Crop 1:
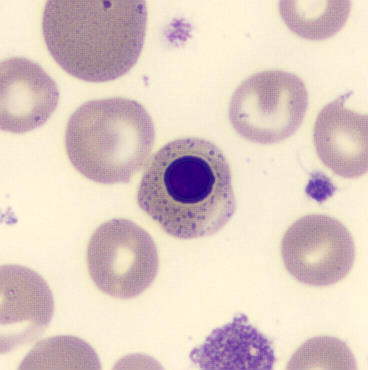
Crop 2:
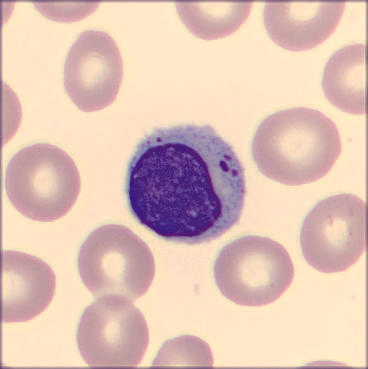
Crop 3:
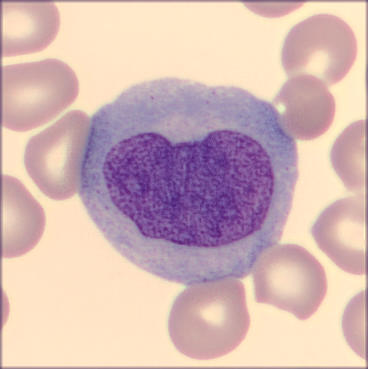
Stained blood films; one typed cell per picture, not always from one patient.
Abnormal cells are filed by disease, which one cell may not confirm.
Crop 1: erythroblast
Crop 2: large granular lymphocyte
Crop 3: monocyte